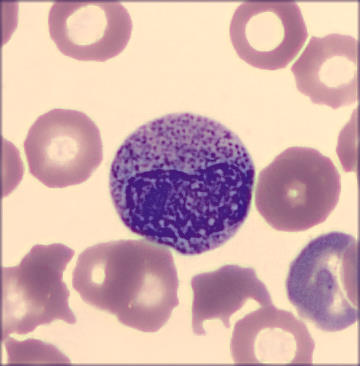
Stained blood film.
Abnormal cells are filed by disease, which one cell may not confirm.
This is a metamyelocyte.